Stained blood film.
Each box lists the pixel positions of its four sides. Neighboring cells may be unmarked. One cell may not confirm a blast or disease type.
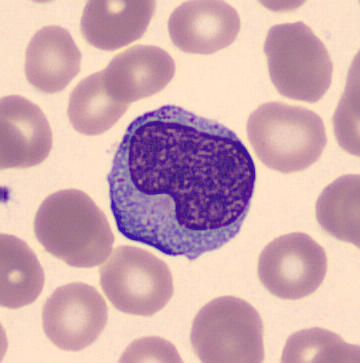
left=106, top=104, right=258, bottom=261: hyperbasophilic/activated lymphocyte